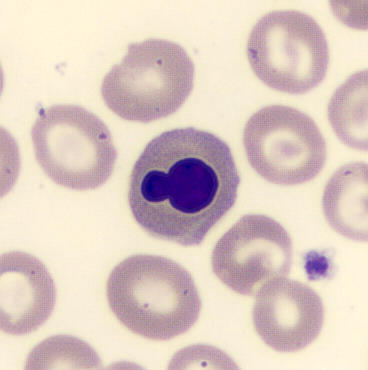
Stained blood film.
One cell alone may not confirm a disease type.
Classified as an erythroblast.